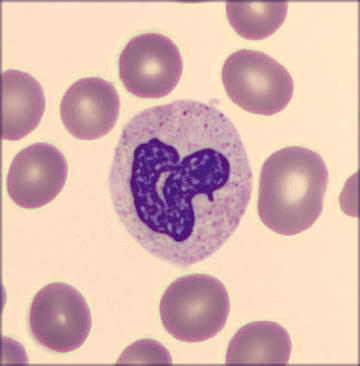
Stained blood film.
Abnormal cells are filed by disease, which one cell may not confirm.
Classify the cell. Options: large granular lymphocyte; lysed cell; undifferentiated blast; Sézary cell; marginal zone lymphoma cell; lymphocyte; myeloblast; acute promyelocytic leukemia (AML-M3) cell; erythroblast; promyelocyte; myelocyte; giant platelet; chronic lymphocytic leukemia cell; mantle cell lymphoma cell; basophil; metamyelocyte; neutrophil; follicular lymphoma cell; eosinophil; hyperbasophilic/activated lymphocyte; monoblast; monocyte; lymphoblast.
Neutrophil.